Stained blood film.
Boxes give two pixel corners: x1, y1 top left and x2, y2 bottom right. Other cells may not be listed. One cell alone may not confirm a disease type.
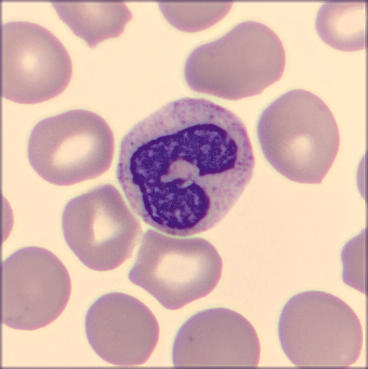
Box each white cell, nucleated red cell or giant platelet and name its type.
Neutrophil: x1=116 y1=95 x2=255 y2=239